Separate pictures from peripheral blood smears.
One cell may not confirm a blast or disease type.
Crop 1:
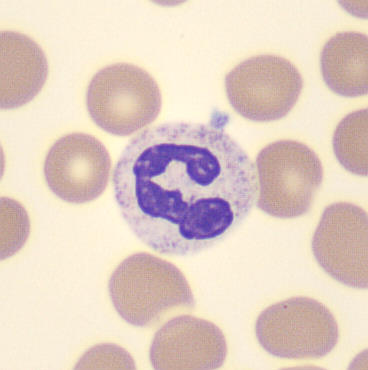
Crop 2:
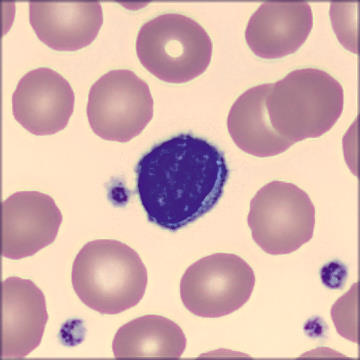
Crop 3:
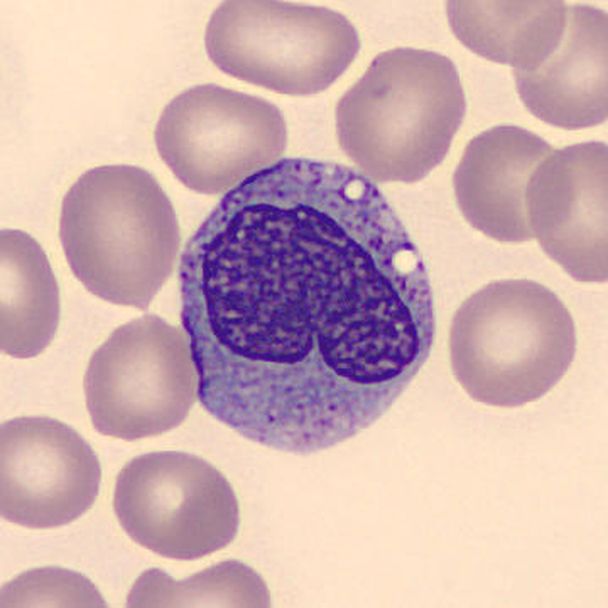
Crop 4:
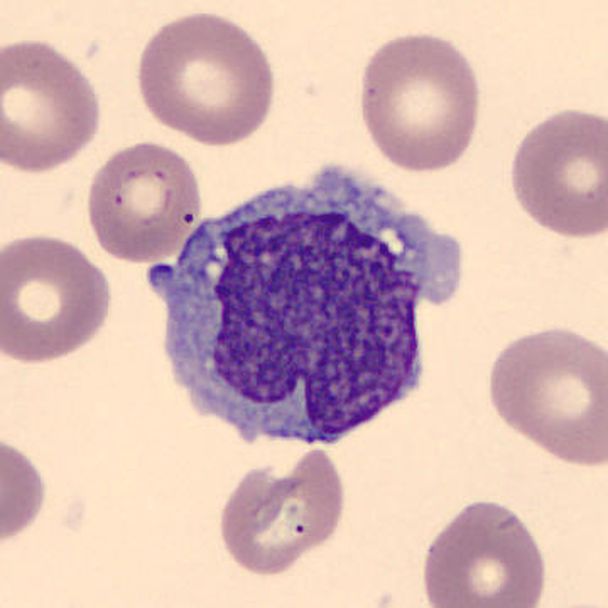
Crop 1: neutrophil
Crop 2: chronic lymphocytic leukemia cell
Crop 3: monocyte
Crop 4: monoblast